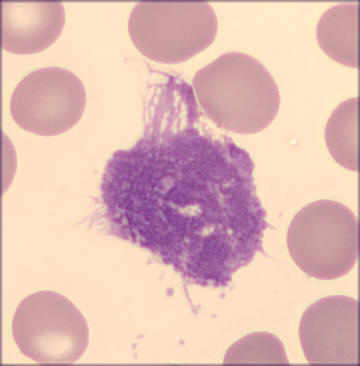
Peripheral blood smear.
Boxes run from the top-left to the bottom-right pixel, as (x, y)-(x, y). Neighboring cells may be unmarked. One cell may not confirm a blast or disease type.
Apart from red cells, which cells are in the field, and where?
Lysed cell: (94, 128)-(268, 290)